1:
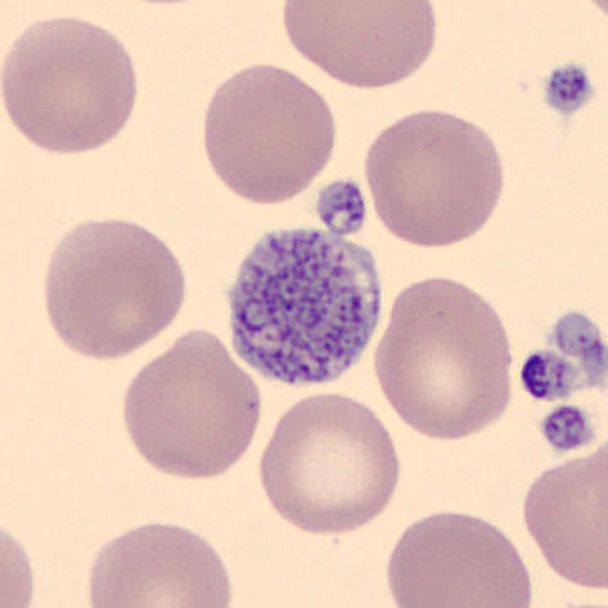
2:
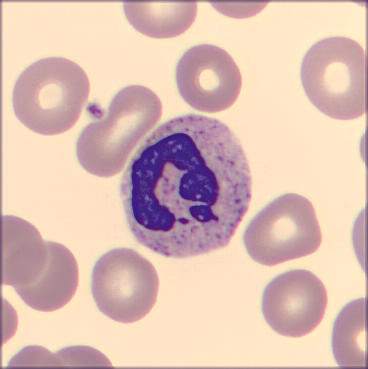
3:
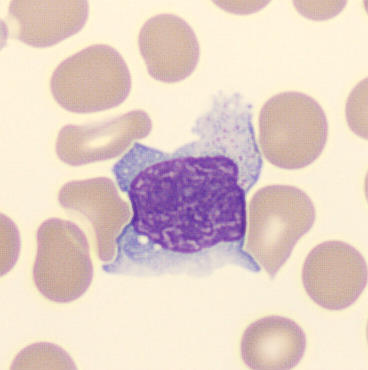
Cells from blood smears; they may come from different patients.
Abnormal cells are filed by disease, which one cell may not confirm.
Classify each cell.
1: giant platelet
2: neutrophil
3: hyperbasophilic/activated lymphocyte